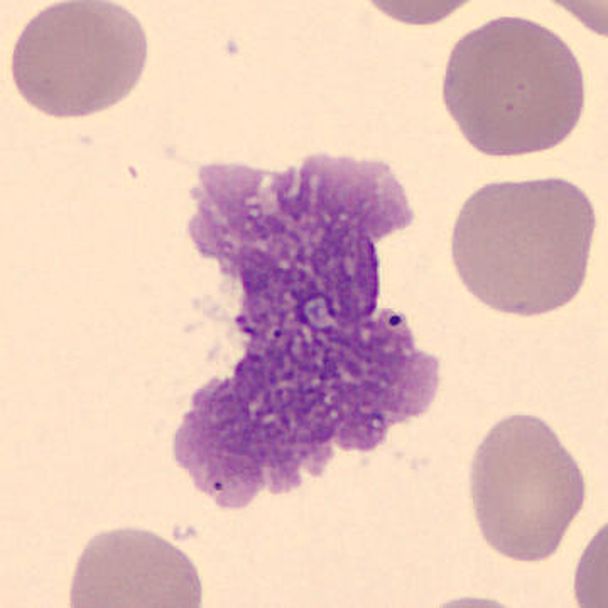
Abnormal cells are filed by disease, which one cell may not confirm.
Peripheral blood smear.
Lysed cell.